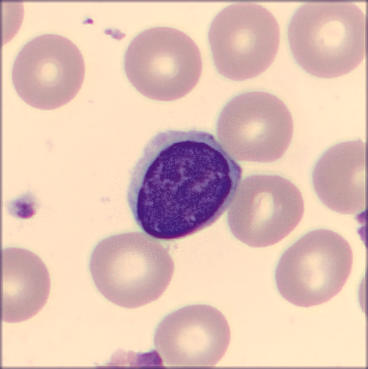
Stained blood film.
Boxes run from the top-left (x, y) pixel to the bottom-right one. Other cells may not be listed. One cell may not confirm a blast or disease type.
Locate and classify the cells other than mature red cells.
Chronic lymphocytic leukemia cell: (127, 126) to (242, 241)